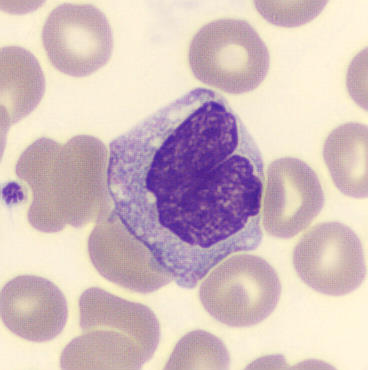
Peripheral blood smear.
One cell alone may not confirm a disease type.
This is a monocyte.